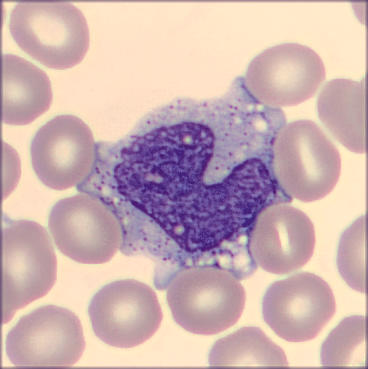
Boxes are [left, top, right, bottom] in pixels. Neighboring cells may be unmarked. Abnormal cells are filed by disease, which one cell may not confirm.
Blood smear, cell morphology.
[86, 83, 286, 290]: monocyte